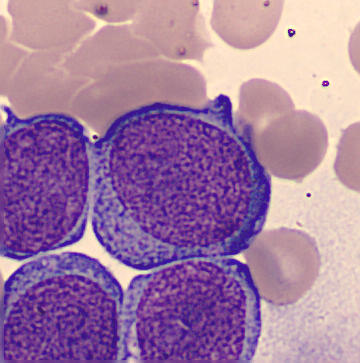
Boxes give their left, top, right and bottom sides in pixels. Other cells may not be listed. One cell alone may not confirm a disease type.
Stained blood film.
left=0, top=104, right=91, bottom=262: monoblast
left=6, top=278, right=105, bottom=363: monoblast
left=88, top=92, right=269, bottom=301: monoblast
left=117, top=252, right=266, bottom=356: monoblast
4 cells are marked: monoblast (4).